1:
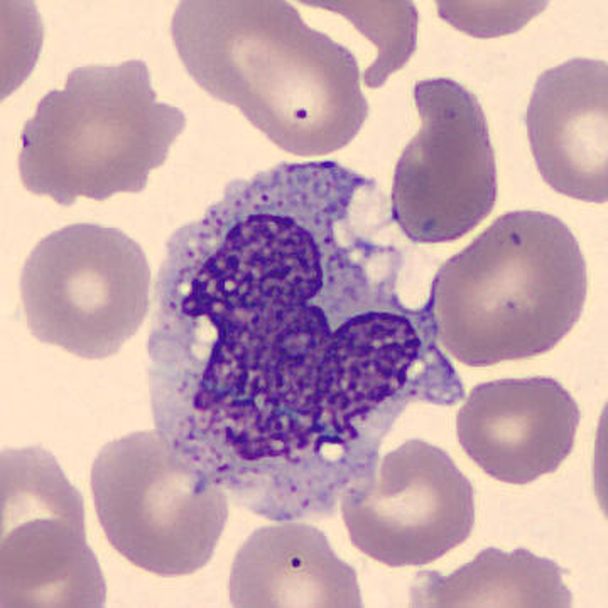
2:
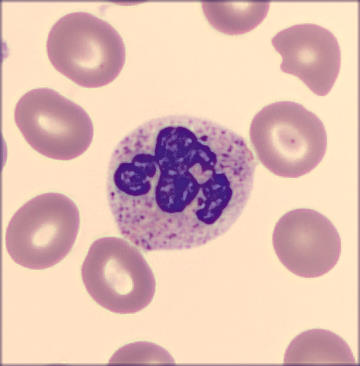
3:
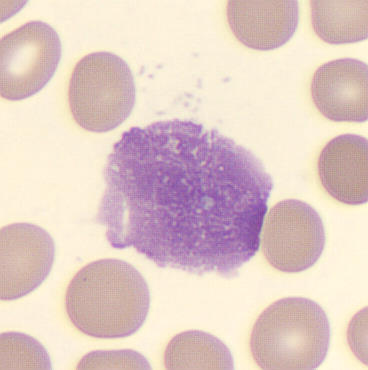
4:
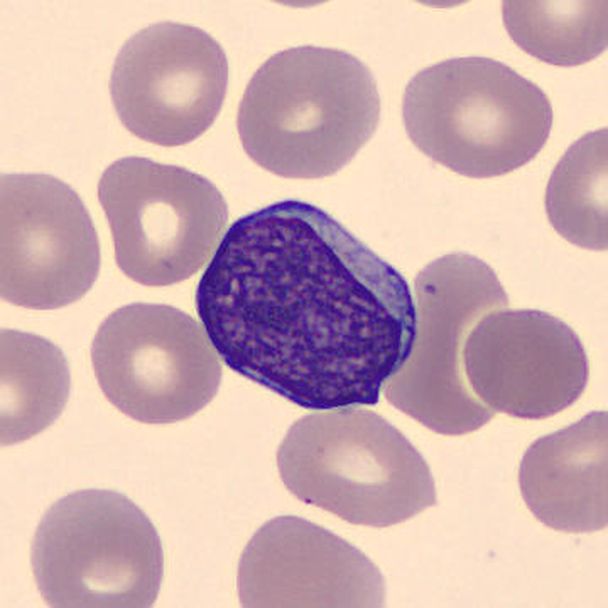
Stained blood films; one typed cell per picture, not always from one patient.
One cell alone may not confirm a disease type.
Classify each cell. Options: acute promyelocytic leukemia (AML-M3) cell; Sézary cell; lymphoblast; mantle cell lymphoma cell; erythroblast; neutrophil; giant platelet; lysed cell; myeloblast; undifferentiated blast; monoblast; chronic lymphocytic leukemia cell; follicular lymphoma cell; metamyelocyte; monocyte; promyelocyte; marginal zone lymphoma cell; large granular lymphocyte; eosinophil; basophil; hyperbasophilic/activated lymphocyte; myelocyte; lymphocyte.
1: monocyte
2: neutrophil
3: lysed cell
4: lymphocyte